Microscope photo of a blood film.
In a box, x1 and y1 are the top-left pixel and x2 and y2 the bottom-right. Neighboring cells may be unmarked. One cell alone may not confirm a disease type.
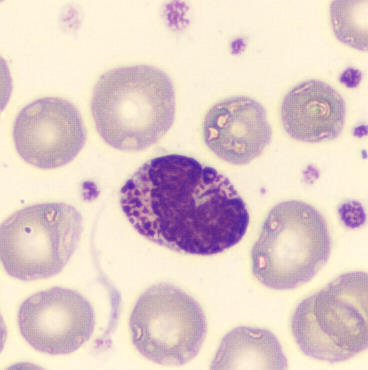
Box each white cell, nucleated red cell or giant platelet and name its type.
Basophil: x1=118 y1=151 x2=251 y2=260